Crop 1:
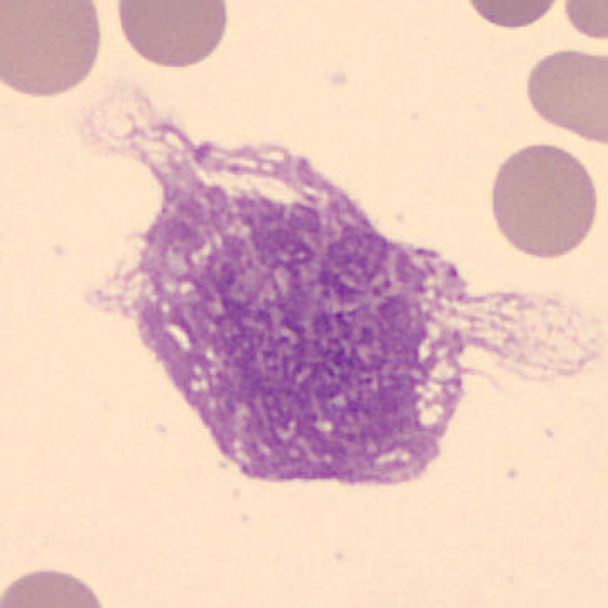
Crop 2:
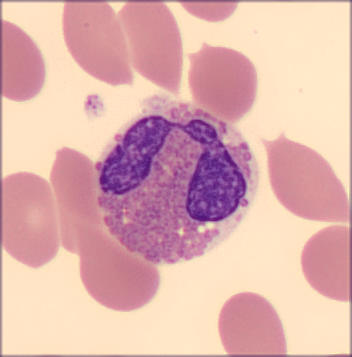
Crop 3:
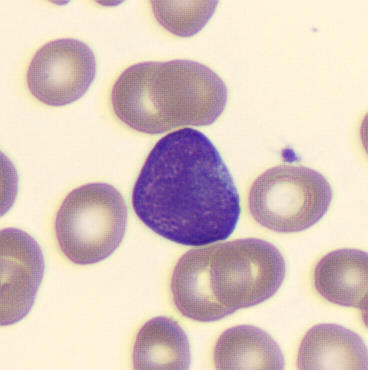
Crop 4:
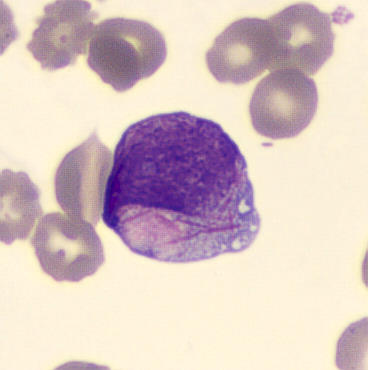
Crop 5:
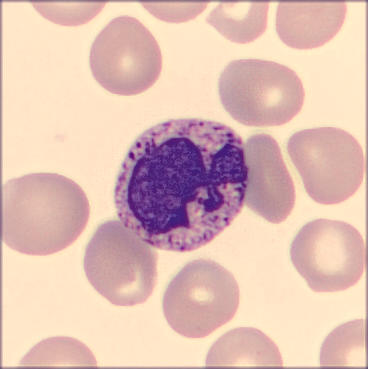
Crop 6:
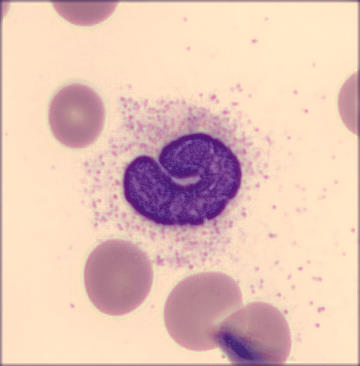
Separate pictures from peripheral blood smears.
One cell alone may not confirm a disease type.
Crop 1: lysed cell
Crop 2: eosinophil
Crop 3: lymphoblast
Crop 4: acute promyelocytic leukemia (AML-M3) cell
Crop 5: basophil
Crop 6: lysed cell